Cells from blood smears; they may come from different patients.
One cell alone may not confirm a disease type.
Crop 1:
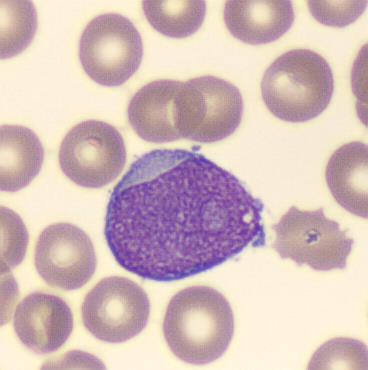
Undifferentiated blast.
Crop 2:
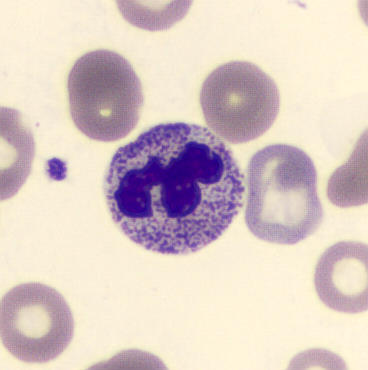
Neutrophil.